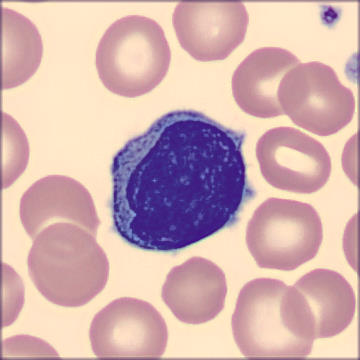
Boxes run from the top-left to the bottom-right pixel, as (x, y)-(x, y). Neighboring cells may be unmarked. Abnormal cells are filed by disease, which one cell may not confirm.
Blood smear, cell morphology.
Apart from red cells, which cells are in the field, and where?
Sézary cell: (106, 108)-(249, 254)